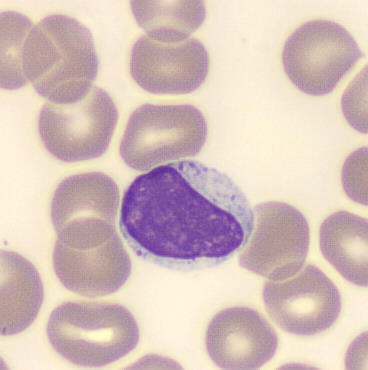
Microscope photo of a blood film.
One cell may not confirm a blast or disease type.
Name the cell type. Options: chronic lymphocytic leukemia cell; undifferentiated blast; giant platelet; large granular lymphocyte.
This is a large granular lymphocyte.